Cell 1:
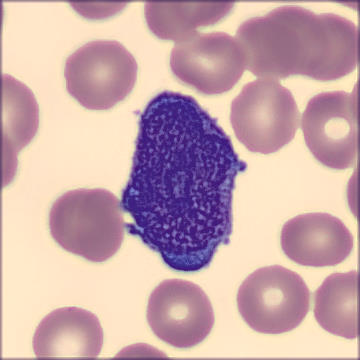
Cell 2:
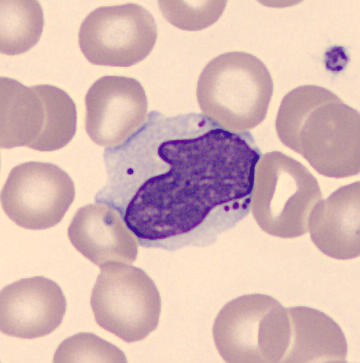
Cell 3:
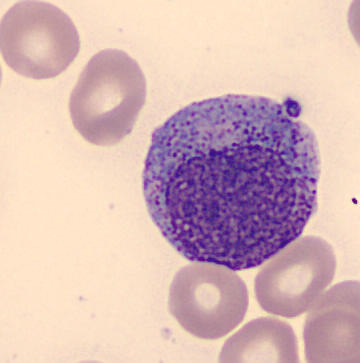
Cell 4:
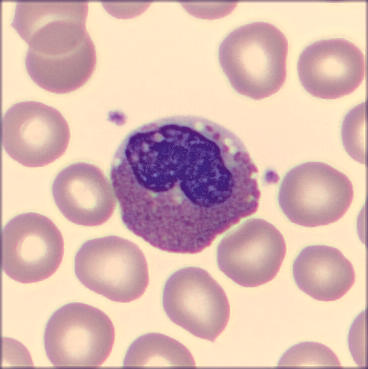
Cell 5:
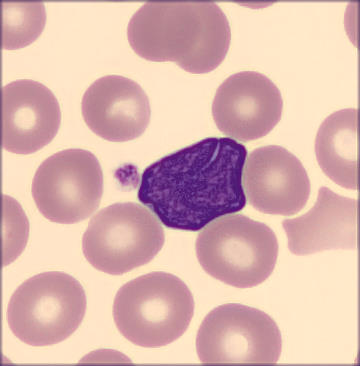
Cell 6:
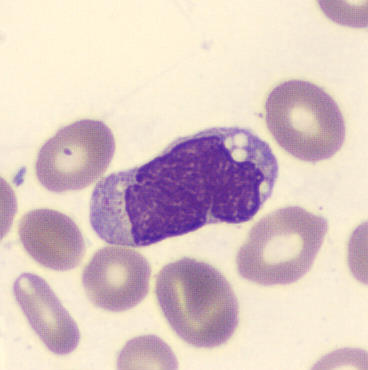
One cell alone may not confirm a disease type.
Stained blood films; one typed cell per picture, not always from one patient.
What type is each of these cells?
Cell 1: acute promyelocytic leukemia (AML-M3) cell
Cell 2: large granular lymphocyte
Cell 3: monocyte
Cell 4: eosinophil
Cell 5: follicular lymphoma cell
Cell 6: monocyte